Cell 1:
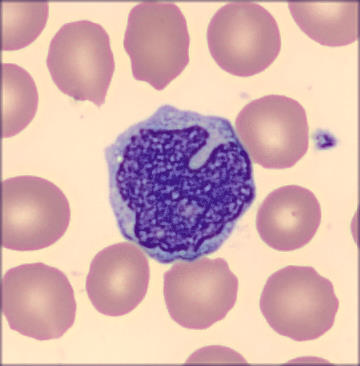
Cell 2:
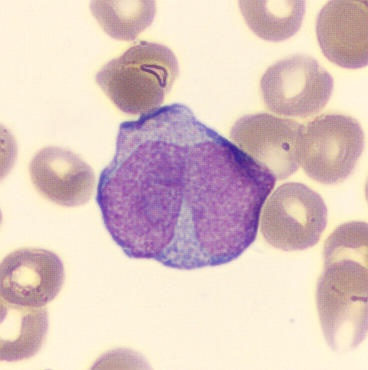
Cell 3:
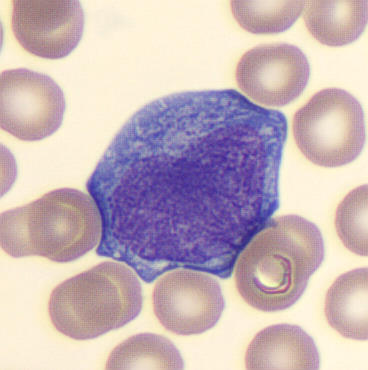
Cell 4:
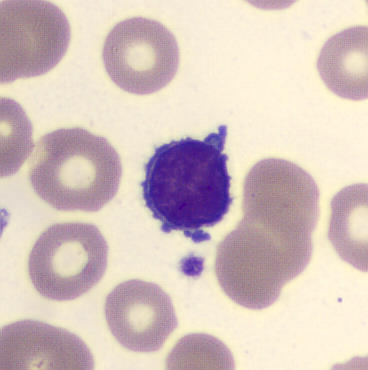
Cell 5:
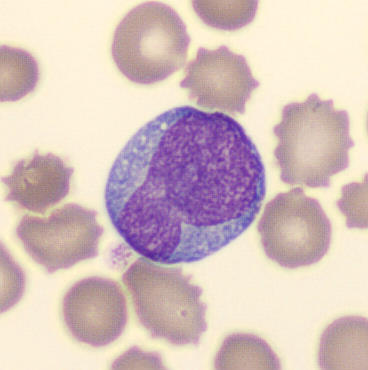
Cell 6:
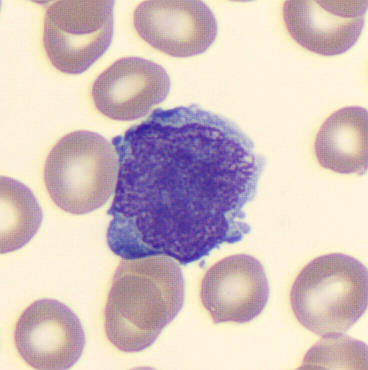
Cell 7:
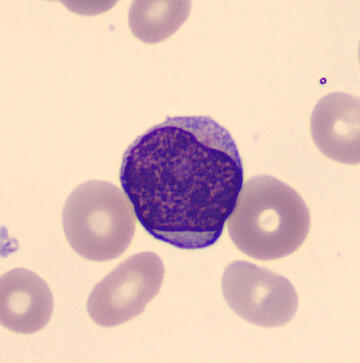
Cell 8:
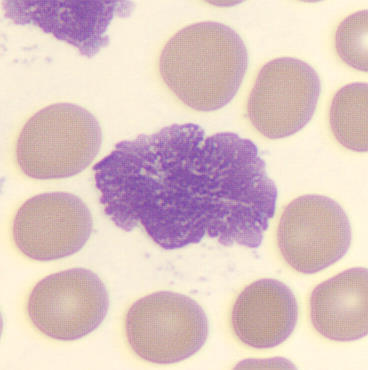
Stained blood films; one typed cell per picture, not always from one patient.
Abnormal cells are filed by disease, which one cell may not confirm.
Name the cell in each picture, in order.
Cell 1: follicular lymphoma cell
Cell 2: acute promyelocytic leukemia (AML-M3) cell
Cell 3: monoblast
Cell 4: lymphocyte
Cell 5: monoblast
Cell 6: mantle cell lymphoma cell
Cell 7: lymphoblast
Cell 8: lysed cell